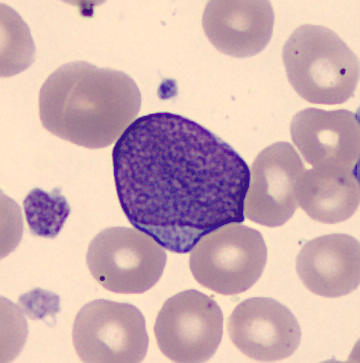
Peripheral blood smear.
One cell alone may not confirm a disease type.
This is a myeloblast.